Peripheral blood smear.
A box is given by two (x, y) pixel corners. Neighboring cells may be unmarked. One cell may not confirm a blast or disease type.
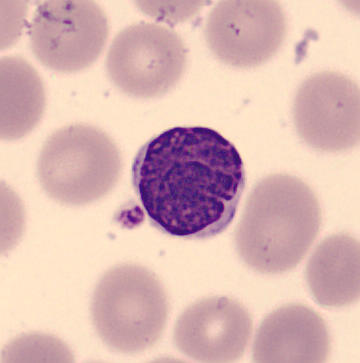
Sézary cell: (131, 121)-(247, 241)